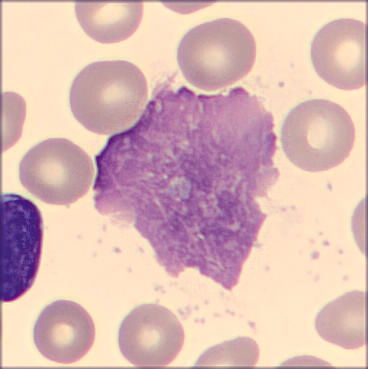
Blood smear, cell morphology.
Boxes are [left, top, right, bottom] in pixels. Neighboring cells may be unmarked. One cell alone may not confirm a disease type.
[91, 81, 273, 286]: lysed cell